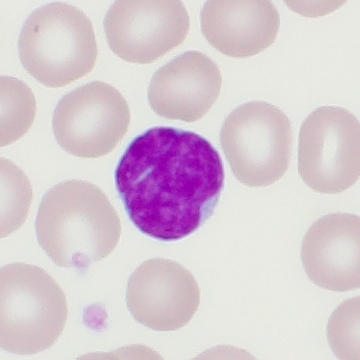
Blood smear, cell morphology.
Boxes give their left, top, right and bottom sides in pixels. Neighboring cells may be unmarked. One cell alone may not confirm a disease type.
left=111, top=122, right=227, bottom=243: follicular lymphoma cell